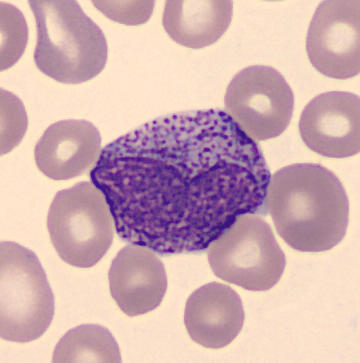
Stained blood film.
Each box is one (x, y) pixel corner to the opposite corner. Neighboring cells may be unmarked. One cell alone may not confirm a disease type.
(89, 104) to (267, 257): promyelocyte